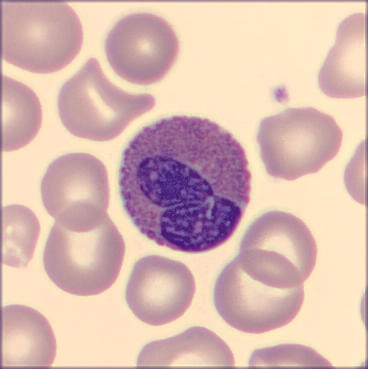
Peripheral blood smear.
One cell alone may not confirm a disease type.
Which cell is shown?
Eosinophil.